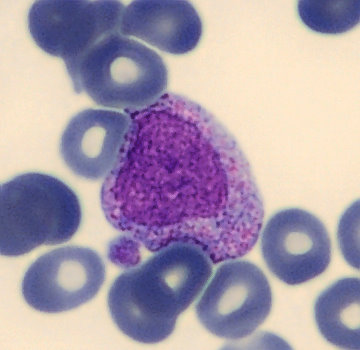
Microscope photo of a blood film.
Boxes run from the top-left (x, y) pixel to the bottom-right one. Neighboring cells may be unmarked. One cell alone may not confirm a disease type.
(96, 92) to (267, 267): myelocyte